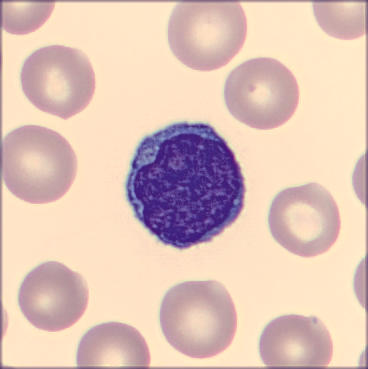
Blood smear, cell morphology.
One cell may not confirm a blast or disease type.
The cell is a lymphocyte.